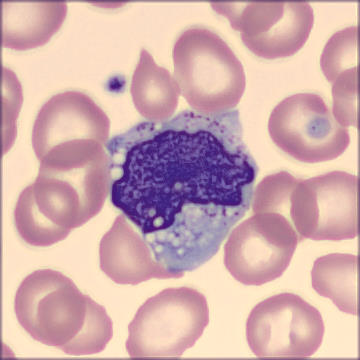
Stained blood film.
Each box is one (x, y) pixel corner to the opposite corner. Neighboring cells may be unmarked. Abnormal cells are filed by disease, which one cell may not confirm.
Monocyte: (105, 108) to (258, 275)